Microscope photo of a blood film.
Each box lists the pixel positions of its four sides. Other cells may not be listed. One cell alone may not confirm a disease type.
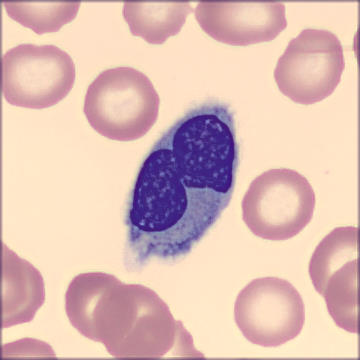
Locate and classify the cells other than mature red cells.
Monocyte: left=122, top=100, right=242, bottom=269